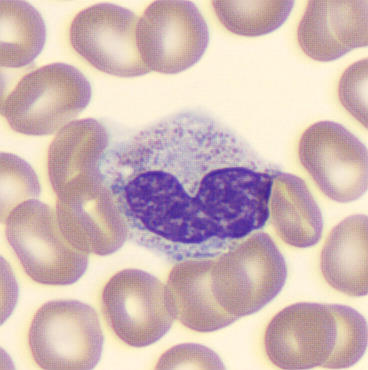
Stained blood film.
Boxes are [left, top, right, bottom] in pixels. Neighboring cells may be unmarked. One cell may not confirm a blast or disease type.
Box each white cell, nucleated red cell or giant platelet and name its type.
Metamyelocyte: [105, 107, 276, 264]